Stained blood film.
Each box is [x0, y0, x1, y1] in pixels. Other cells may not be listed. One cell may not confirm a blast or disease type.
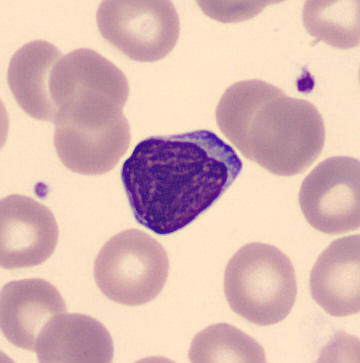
Chronic lymphocytic leukemia cell: [119, 127, 242, 235]